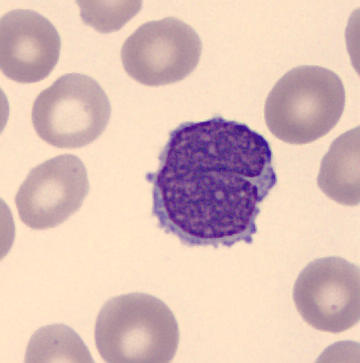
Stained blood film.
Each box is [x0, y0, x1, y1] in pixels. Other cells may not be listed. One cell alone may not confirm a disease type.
[148, 114, 278, 251]: mantle cell lymphoma cell